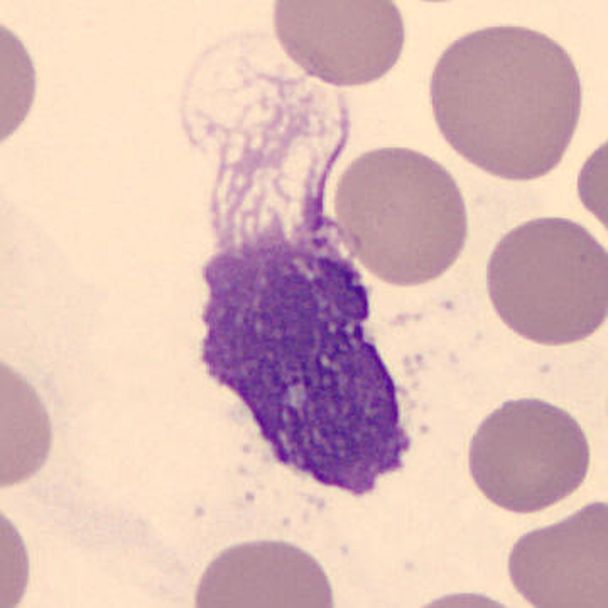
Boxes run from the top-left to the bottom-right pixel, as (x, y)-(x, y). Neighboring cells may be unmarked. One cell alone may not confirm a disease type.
Blood smear, cell morphology.
(198, 227)-(411, 496): lysed cell